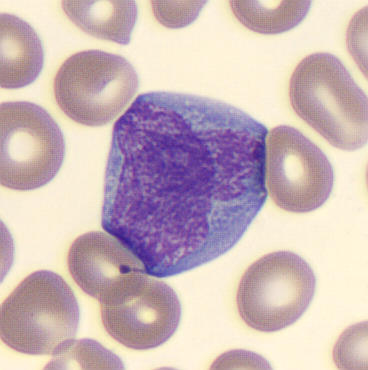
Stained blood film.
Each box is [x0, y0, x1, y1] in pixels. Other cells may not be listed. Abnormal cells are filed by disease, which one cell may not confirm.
Myeloblast: [94, 87, 268, 278]